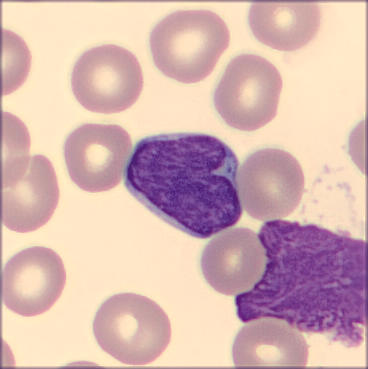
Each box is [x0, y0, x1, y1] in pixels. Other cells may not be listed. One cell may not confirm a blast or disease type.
Stained blood film.
Chronic lymphocytic leukemia cell: [124, 128, 243, 241]
Lysed cell: [236, 169, 359, 324]